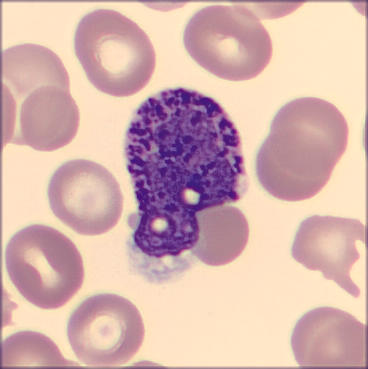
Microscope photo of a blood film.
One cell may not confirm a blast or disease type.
Classified as a basophil.